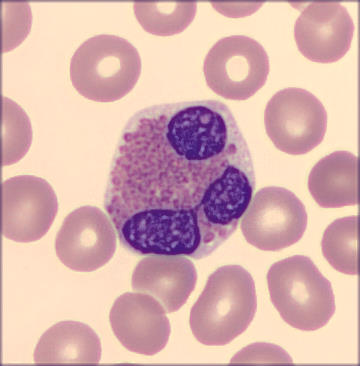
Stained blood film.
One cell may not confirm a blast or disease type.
Cell type: eosinophil.